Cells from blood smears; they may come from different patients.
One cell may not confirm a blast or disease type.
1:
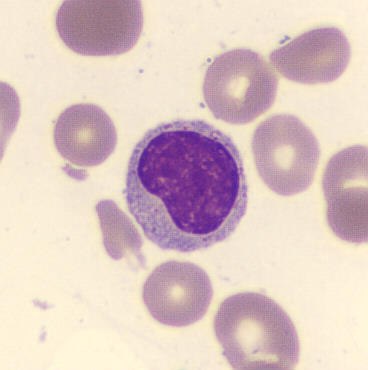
Lymphocyte.
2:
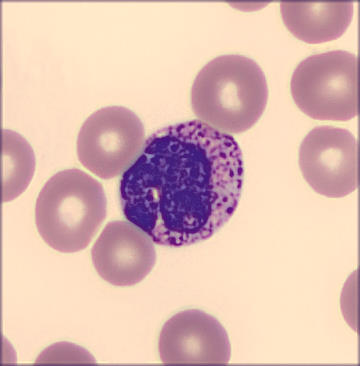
Basophil.